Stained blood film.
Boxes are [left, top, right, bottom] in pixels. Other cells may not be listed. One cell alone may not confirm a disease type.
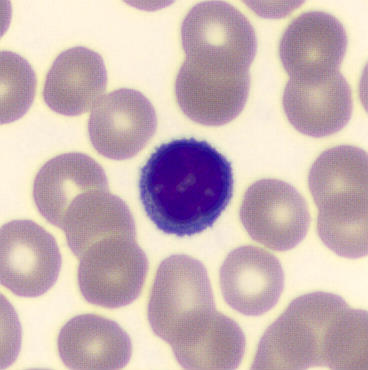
[136, 134, 237, 239]: lymphocyte